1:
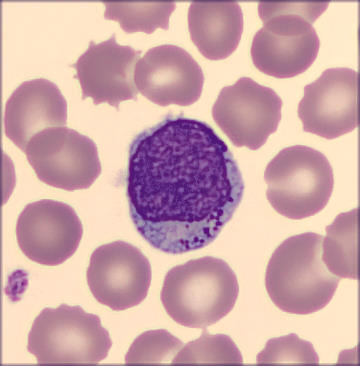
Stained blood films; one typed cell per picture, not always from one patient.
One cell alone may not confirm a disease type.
Large granular lymphocyte.
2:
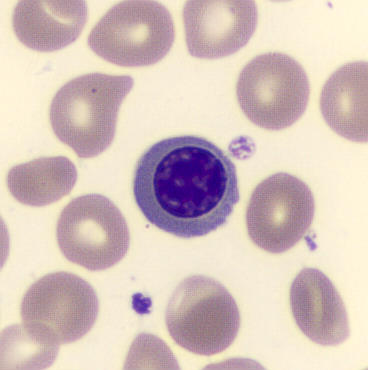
Erythroblast.
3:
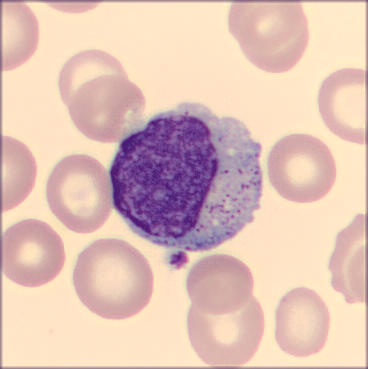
Large granular lymphocyte.